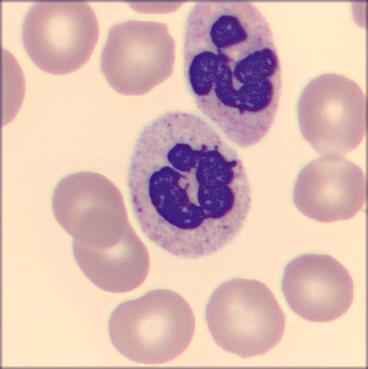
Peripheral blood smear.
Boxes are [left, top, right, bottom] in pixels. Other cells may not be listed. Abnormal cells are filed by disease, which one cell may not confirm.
Neutrophil: [117, 97, 236, 244]
Neutrophil: [175, 3, 303, 153]